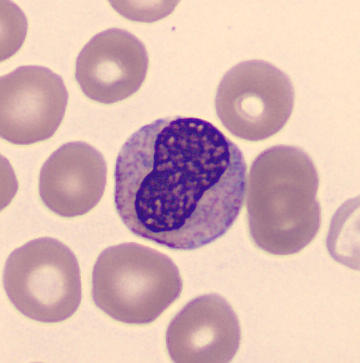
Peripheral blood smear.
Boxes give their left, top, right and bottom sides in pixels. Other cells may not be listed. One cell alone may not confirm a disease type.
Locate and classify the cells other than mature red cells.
Metamyelocyte: left=109, top=114, right=247, bottom=252